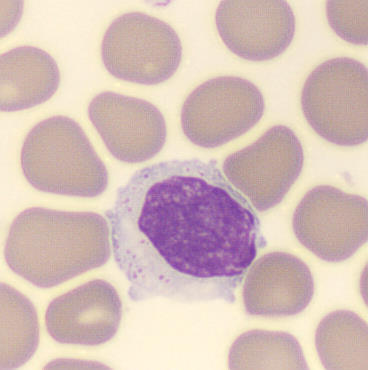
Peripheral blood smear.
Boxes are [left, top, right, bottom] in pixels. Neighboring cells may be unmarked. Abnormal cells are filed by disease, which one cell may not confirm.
Large granular lymphocyte: [106, 154, 260, 306]